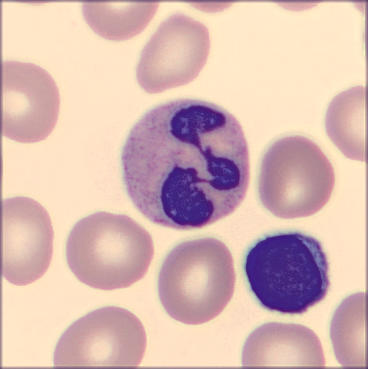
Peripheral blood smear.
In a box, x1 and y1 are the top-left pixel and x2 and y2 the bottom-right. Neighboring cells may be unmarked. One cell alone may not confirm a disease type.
Neutrophil: x1=119 y1=97 x2=252 y2=230
Lymphocyte: x1=241 y1=227 x2=331 y2=314